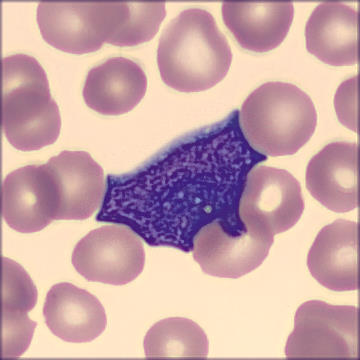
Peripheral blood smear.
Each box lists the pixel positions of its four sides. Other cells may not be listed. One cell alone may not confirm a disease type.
left=96, top=117, right=264, bottom=253: lymphoblast